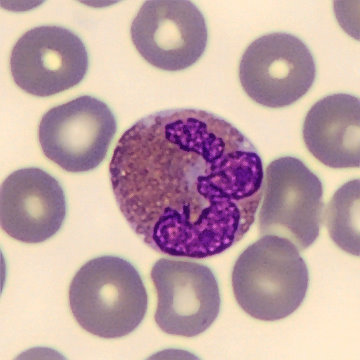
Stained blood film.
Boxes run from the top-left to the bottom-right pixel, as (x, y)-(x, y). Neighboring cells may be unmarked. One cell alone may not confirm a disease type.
Eosinophil: (107, 104)-(268, 261)